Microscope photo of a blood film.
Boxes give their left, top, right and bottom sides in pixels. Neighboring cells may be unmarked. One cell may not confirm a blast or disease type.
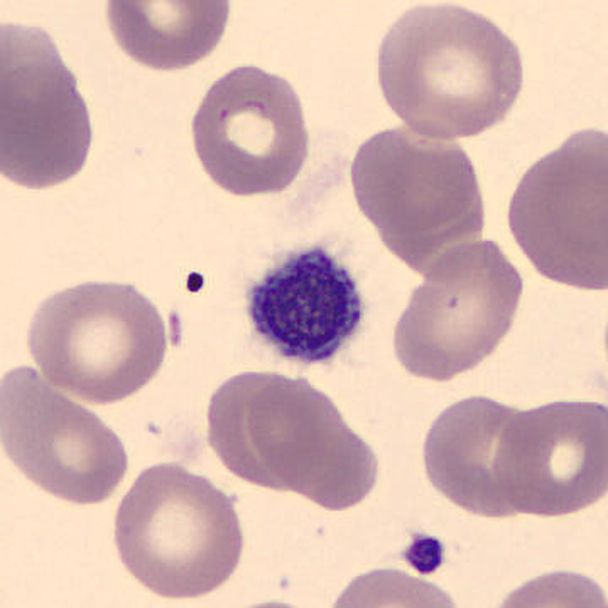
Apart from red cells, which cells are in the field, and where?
Giant platelet: left=244, top=244, right=370, bottom=367